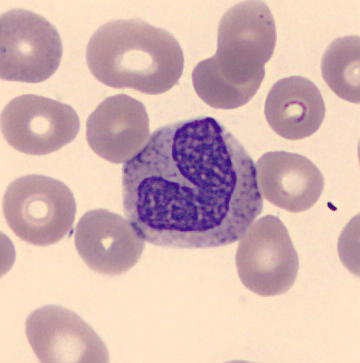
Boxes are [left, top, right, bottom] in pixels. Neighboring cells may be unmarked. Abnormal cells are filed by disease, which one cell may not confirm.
Peripheral blood smear.
Metamyelocyte: [119, 115, 262, 253]